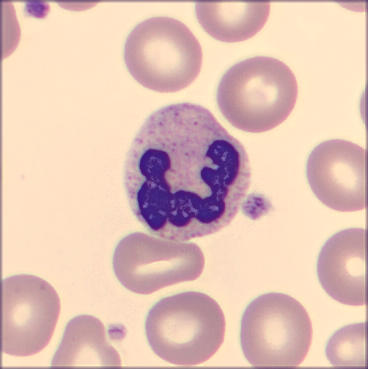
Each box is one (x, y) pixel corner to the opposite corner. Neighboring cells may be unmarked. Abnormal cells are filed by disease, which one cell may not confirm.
Blood smear, cell morphology.
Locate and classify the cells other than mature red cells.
Neutrophil: (123, 101) to (251, 243)